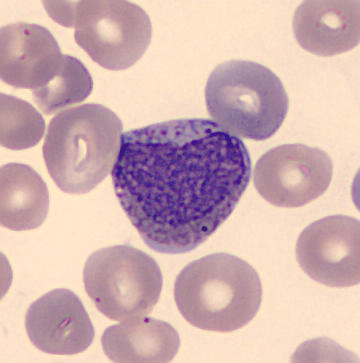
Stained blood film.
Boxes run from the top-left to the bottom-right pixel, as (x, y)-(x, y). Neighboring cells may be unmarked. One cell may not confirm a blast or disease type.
Myelocyte: (109, 116)-(252, 256)